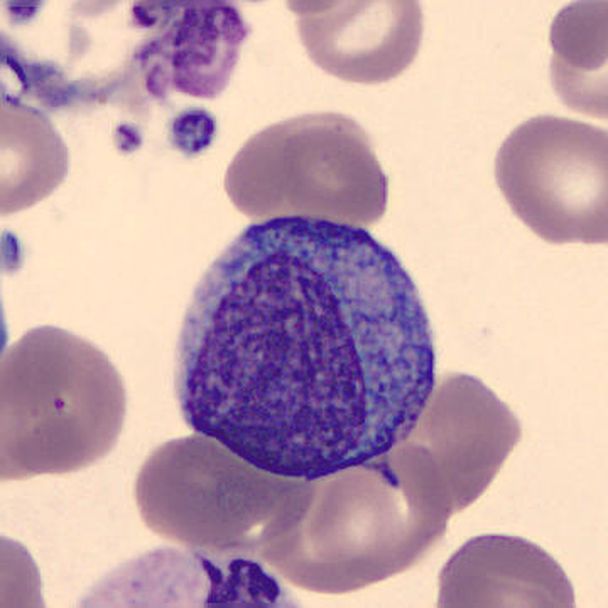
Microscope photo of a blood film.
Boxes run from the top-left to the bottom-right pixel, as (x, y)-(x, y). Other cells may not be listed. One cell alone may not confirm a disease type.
(172, 215)-(438, 480): myeloblast